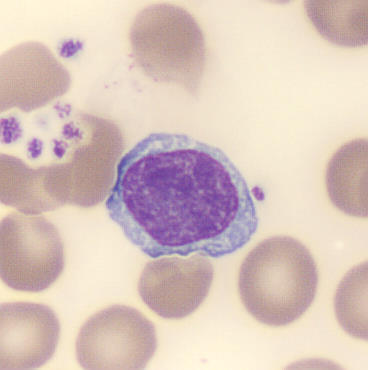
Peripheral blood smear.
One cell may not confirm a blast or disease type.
Classified as a hyperbasophilic/activated lymphocyte.